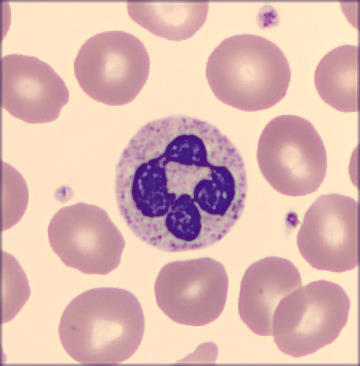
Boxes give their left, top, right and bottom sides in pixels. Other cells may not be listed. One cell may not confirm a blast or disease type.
Microscope photo of a blood film.
Neutrophil: left=113, top=114, right=250, bottom=256